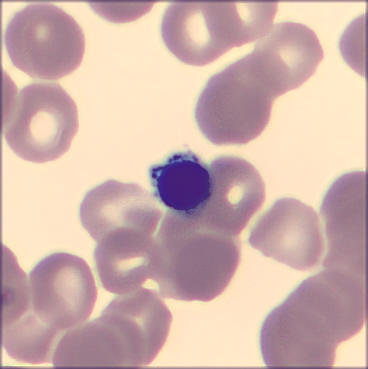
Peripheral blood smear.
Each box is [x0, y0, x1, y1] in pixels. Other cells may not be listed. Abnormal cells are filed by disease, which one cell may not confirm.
Erythroblast: [145, 149, 214, 215]